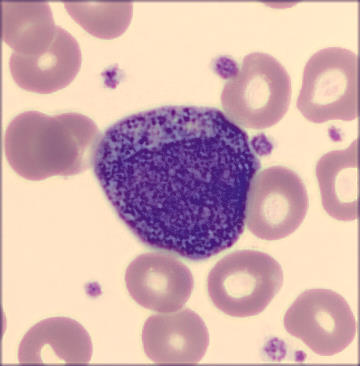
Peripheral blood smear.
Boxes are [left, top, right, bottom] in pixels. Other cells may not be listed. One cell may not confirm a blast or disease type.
Myelocyte: [93, 102, 258, 263]